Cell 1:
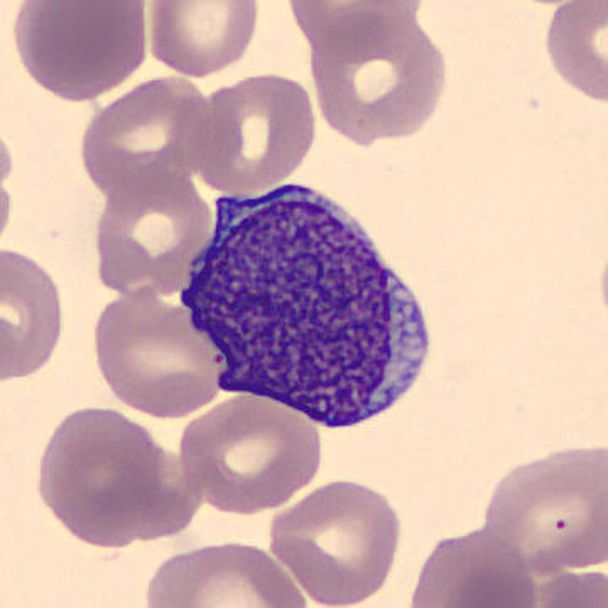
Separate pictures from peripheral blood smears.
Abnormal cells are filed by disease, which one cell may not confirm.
Myeloblast.
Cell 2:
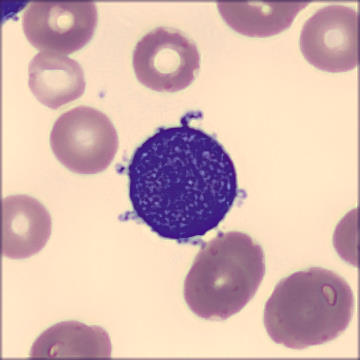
Undifferentiated blast.
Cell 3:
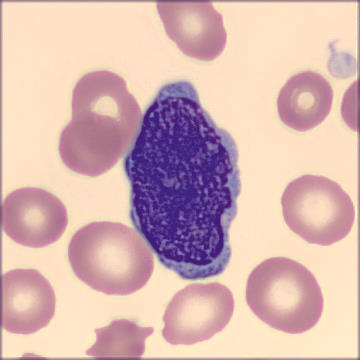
Undifferentiated blast.